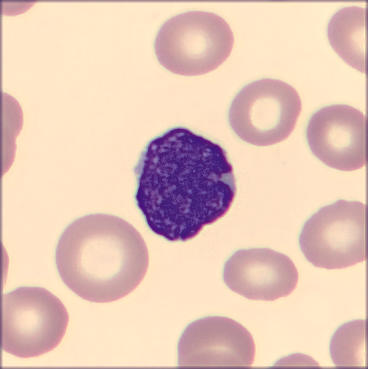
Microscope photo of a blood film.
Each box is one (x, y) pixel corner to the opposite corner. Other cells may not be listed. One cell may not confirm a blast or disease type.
Lymphoblast: (132, 124) to (235, 241)